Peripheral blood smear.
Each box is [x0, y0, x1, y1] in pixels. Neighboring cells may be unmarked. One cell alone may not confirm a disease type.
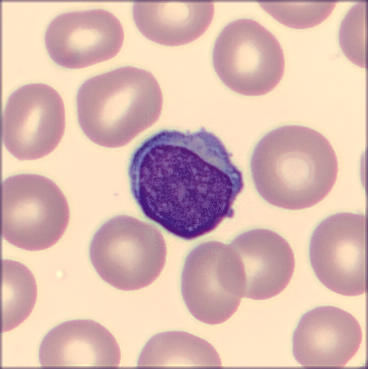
Lymphocyte: [128, 125, 242, 239]